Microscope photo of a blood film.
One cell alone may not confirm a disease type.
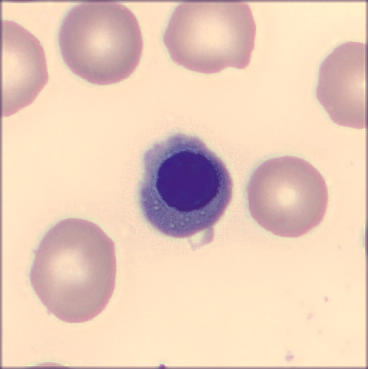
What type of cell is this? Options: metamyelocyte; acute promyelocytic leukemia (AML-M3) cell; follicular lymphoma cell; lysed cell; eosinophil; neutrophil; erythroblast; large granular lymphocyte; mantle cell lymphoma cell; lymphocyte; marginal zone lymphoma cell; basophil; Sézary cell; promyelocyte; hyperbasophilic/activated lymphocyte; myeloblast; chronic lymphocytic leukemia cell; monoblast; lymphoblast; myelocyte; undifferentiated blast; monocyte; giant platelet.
The cell is an erythroblast.